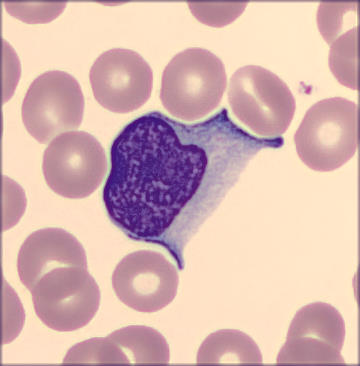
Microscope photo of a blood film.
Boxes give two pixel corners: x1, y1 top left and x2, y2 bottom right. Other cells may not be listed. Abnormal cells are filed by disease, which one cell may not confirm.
Hyperbasophilic/activated lymphocyte: x1=94 y1=91 x2=250 y2=246